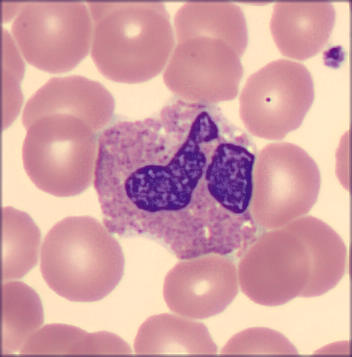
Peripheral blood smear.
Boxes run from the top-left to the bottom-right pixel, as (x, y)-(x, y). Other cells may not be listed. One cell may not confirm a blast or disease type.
Eosinophil: (93, 98)-(256, 262)